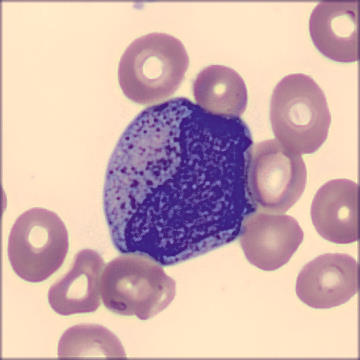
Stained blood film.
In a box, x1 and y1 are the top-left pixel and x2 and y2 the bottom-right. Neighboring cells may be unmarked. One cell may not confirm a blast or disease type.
x1=100 y1=96 x2=261 y2=268: acute promyelocytic leukemia (AML-M3) cell